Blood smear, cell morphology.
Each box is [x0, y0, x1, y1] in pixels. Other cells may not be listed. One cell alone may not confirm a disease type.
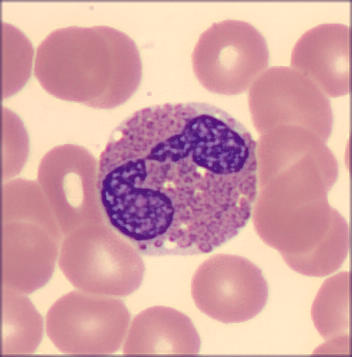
Eosinophil: [96, 100, 258, 258]